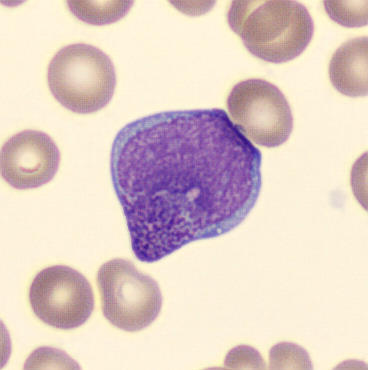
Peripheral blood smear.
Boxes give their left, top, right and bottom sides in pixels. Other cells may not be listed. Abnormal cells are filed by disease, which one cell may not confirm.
left=107, top=99, right=265, bottom=264: acute promyelocytic leukemia (AML-M3) cell